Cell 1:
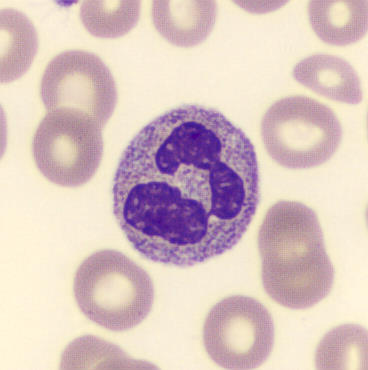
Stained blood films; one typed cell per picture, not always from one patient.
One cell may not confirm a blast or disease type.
Neutrophil.
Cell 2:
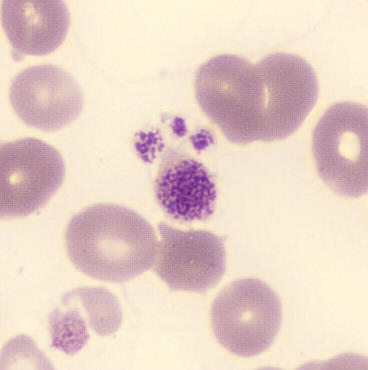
Giant platelet.
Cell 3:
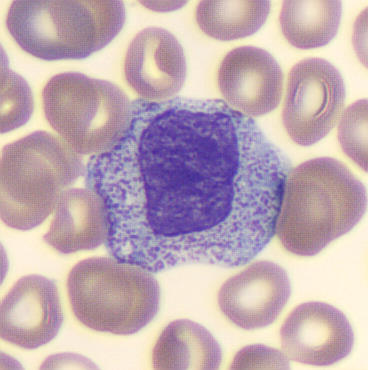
Myelocyte.
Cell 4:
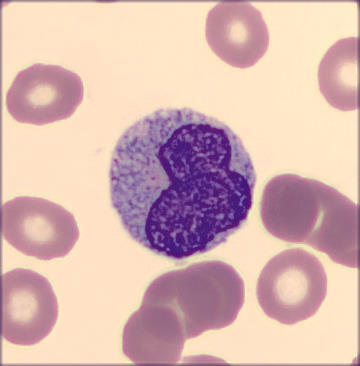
Monocyte.